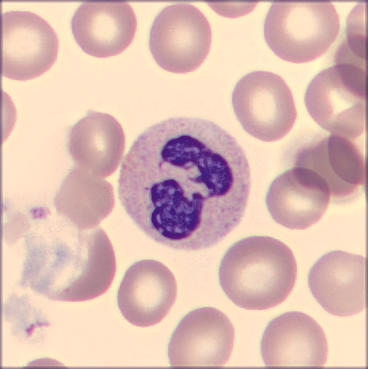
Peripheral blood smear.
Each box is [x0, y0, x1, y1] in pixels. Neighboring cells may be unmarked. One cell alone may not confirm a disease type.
Neutrophil: [118, 115, 253, 251]